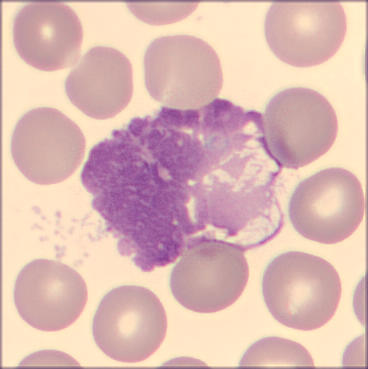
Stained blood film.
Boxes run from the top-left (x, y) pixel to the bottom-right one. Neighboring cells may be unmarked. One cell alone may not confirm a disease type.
Lysed cell: (82, 101) to (276, 272)